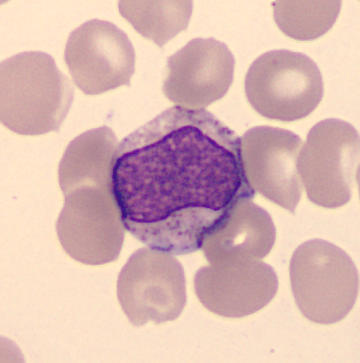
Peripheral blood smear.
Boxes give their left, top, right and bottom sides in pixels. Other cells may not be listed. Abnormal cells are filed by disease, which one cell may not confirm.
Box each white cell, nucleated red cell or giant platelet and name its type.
Metamyelocyte: left=107, top=103, right=252, bottom=253